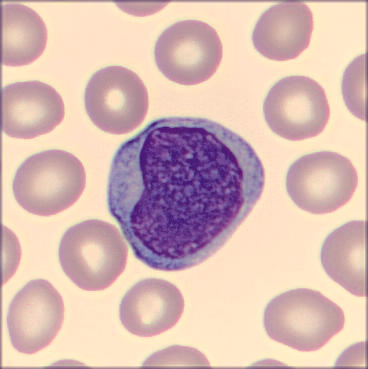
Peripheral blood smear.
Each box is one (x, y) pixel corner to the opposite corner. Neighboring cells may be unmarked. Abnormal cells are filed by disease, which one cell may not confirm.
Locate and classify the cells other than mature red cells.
Chronic lymphocytic leukemia cell: (103, 113) to (265, 274)